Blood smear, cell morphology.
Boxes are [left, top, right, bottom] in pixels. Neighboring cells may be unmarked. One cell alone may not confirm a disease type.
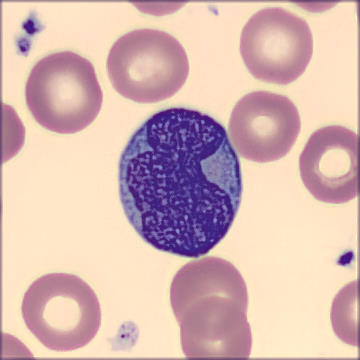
Myeloblast: [115, 105, 246, 257]